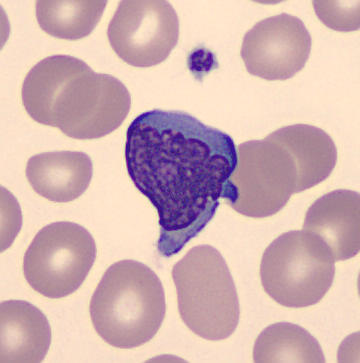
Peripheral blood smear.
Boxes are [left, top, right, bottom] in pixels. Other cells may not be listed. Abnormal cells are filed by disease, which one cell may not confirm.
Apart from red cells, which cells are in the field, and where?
Hyperbasophilic/activated lymphocyte: [123, 108, 237, 256]